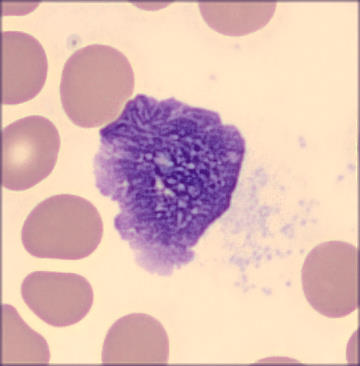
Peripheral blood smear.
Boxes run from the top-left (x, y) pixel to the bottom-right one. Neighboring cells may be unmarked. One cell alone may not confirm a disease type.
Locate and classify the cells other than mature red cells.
Lysed cell: (91, 91) to (247, 277)